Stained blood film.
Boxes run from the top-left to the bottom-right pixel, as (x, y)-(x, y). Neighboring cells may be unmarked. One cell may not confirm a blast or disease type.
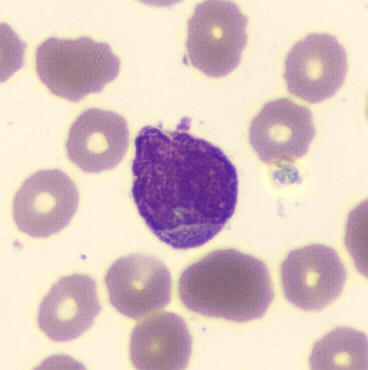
(128, 118)-(241, 251): acute promyelocytic leukemia (AML-M3) cell